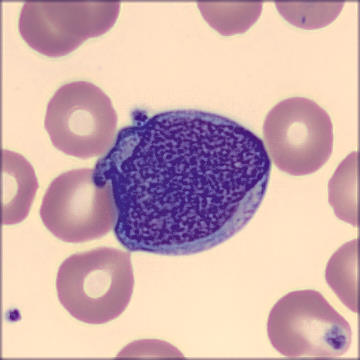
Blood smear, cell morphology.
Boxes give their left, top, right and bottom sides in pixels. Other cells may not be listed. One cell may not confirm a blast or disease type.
Myeloblast: left=95, top=104, right=272, bottom=256